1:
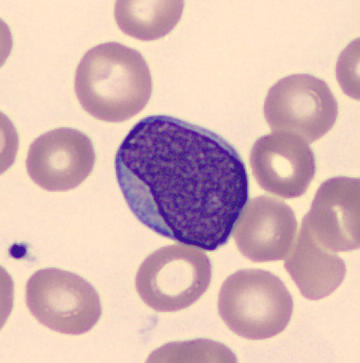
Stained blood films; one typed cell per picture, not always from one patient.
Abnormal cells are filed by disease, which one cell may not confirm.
Lymphoblast.
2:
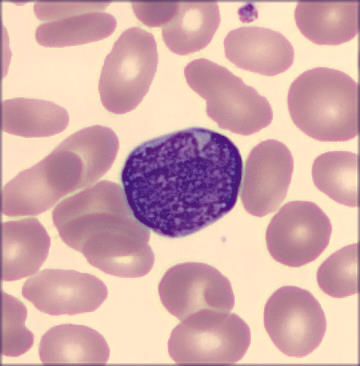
Lymphoblast.
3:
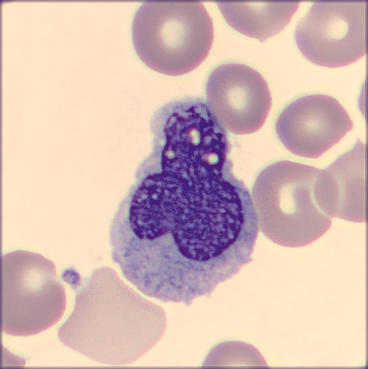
Monocyte.
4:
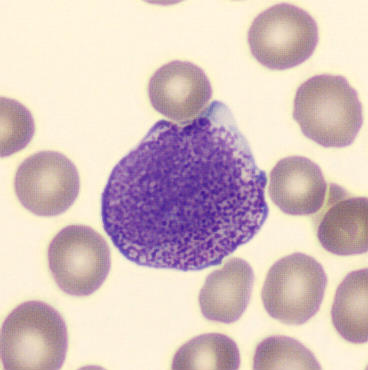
Acute promyelocytic leukemia (AML-M3) cell.
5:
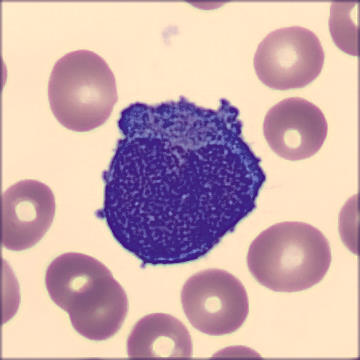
Acute promyelocytic leukemia (AML-M3) cell.
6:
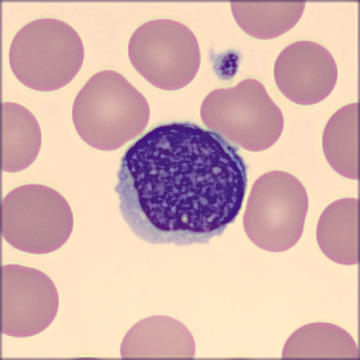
Chronic lymphocytic leukemia cell.